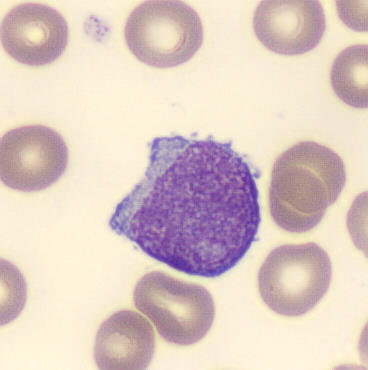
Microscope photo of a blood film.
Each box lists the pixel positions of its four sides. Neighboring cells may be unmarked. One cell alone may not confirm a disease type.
Undifferentiated blast: left=105, top=128, right=265, bottom=281